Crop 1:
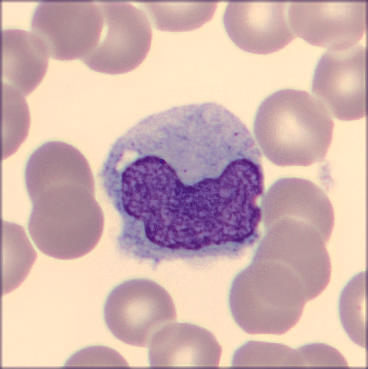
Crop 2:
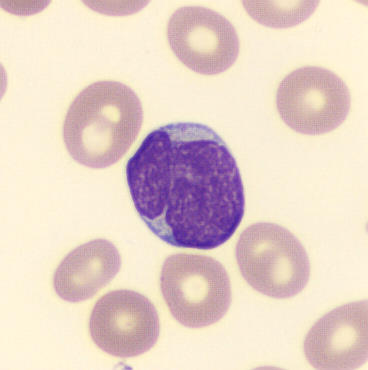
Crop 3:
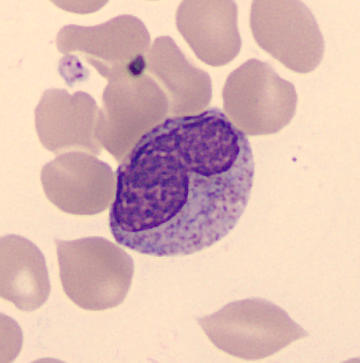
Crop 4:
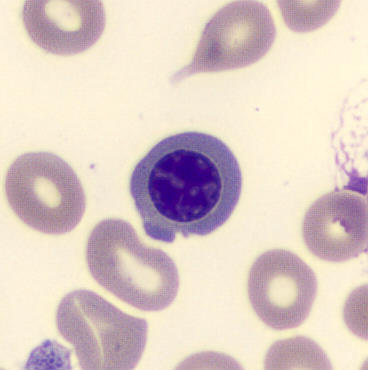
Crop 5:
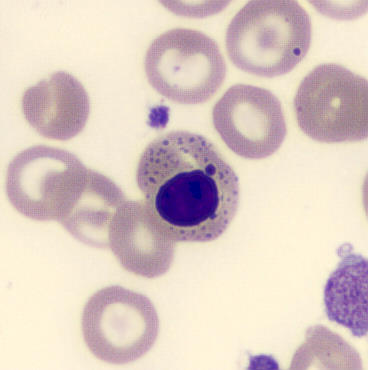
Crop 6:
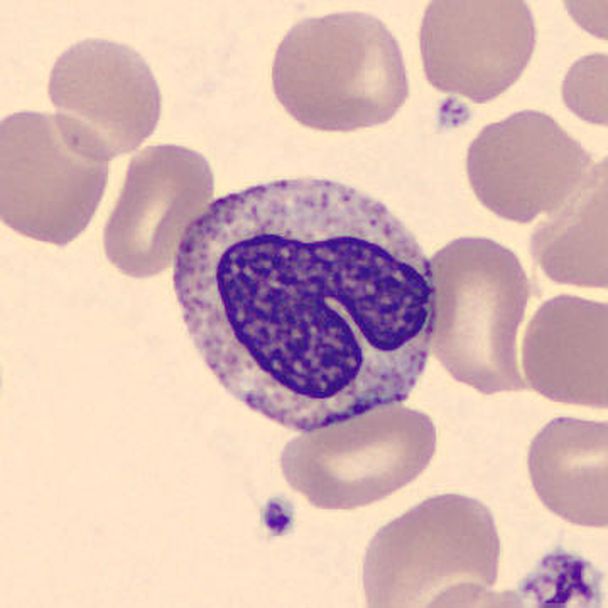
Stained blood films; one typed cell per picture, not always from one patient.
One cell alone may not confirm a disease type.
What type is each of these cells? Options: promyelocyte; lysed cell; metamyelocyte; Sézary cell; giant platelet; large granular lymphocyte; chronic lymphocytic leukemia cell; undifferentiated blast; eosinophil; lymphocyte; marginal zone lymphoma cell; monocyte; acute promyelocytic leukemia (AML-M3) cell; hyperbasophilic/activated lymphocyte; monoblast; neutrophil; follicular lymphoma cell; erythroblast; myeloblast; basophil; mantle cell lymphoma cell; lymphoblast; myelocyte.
Crop 1: monocyte
Crop 2: mantle cell lymphoma cell
Crop 3: metamyelocyte
Crop 4: erythroblast
Crop 5: erythroblast
Crop 6: metamyelocyte